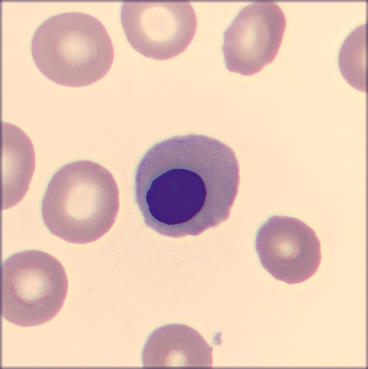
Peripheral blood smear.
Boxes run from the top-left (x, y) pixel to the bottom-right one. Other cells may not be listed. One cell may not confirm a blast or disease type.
(133, 133) to (239, 239): erythroblast